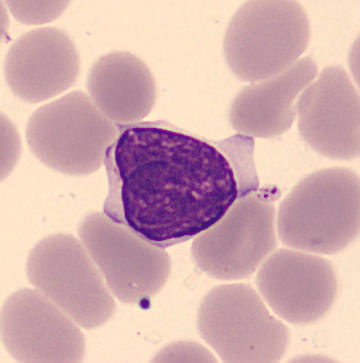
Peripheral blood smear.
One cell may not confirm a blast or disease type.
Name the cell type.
Sézary cell.